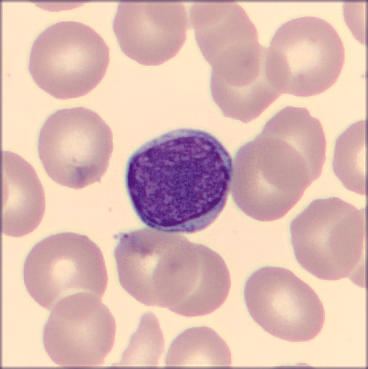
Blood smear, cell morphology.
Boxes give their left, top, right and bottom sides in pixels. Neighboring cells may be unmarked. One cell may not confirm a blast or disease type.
left=123, top=125, right=232, bottom=234: lymphocyte